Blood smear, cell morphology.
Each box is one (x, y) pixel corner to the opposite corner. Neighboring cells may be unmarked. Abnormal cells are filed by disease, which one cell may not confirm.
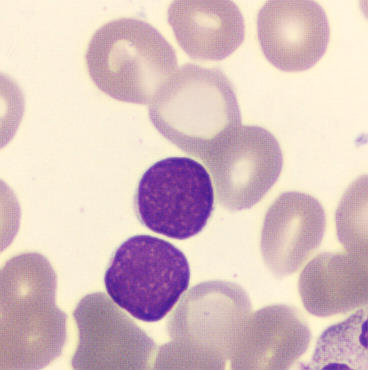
(102, 233) to (190, 321): follicular lymphoma cell
(132, 154) to (217, 238): follicular lymphoma cell